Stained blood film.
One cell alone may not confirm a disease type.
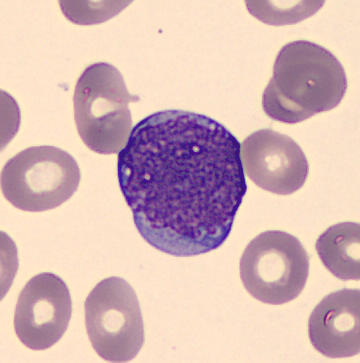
Myeloblast.